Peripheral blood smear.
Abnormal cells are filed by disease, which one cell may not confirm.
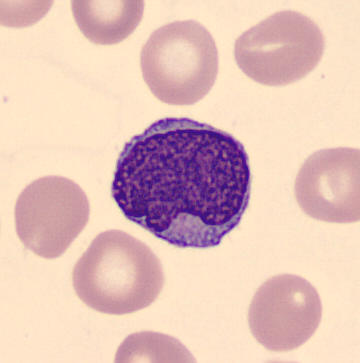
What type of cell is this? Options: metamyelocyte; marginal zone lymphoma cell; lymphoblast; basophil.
Marginal zone lymphoma cell.